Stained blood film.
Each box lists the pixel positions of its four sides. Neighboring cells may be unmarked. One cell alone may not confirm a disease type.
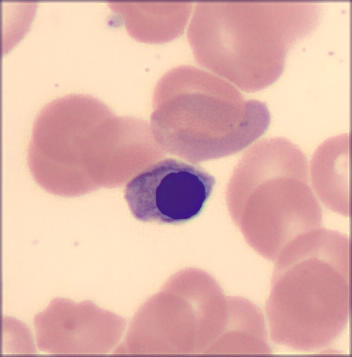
Erythroblast: left=123, top=158, right=216, bottom=223